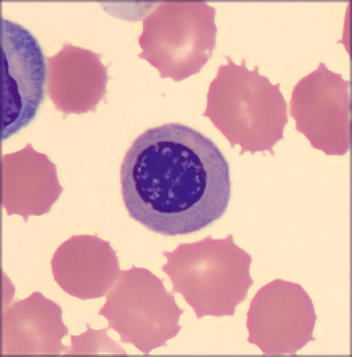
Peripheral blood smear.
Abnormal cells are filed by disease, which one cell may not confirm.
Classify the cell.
Erythroblast.